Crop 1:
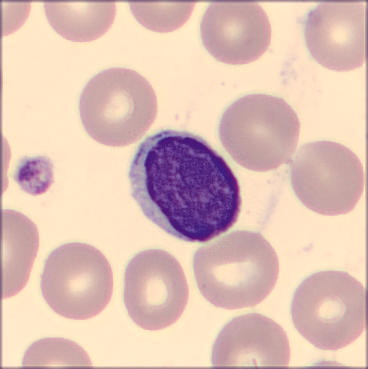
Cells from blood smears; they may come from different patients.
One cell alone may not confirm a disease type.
Chronic lymphocytic leukemia cell.
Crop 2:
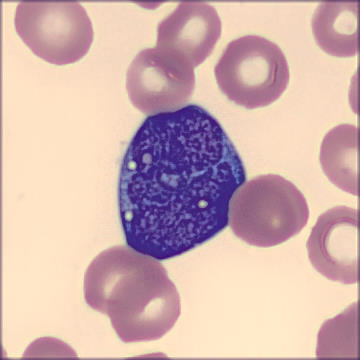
Undifferentiated blast.